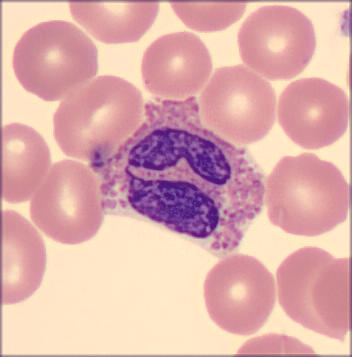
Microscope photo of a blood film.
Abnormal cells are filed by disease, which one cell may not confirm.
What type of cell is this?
The cell is an eosinophil.